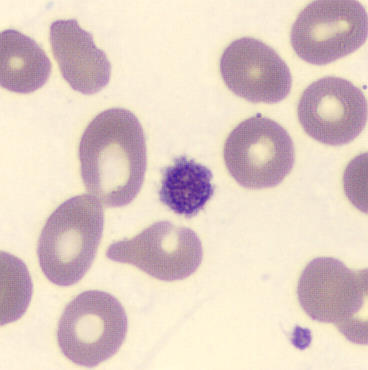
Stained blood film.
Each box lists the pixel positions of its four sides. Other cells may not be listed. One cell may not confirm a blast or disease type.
Giant platelet: left=149, top=142, right=202, bottom=212